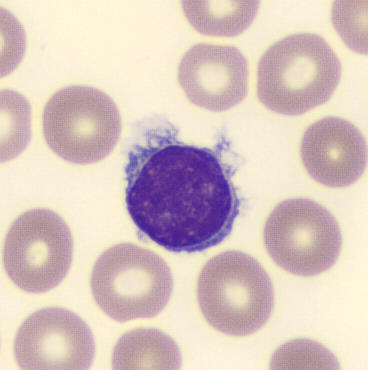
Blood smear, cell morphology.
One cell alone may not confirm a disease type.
Cell type: marginal zone lymphoma cell.